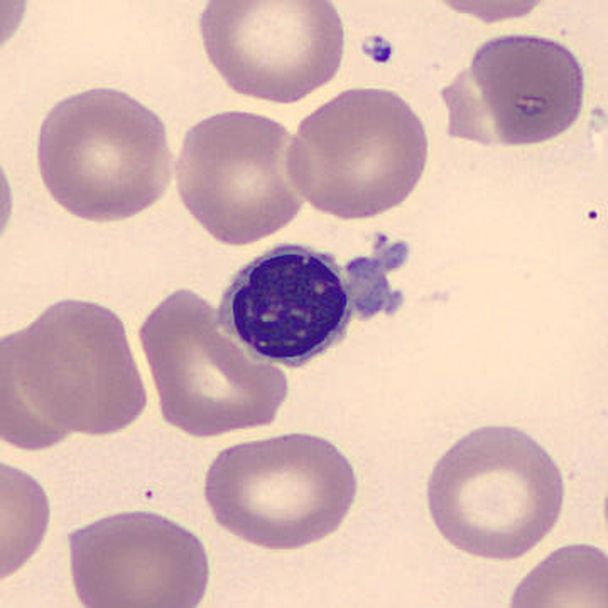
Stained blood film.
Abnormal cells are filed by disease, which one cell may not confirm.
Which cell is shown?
Erythroblast.